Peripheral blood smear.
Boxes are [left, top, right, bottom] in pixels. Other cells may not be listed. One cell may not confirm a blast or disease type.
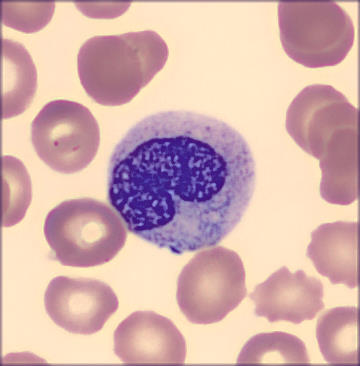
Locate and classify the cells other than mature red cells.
Metamyelocyte: [105, 106, 257, 255]